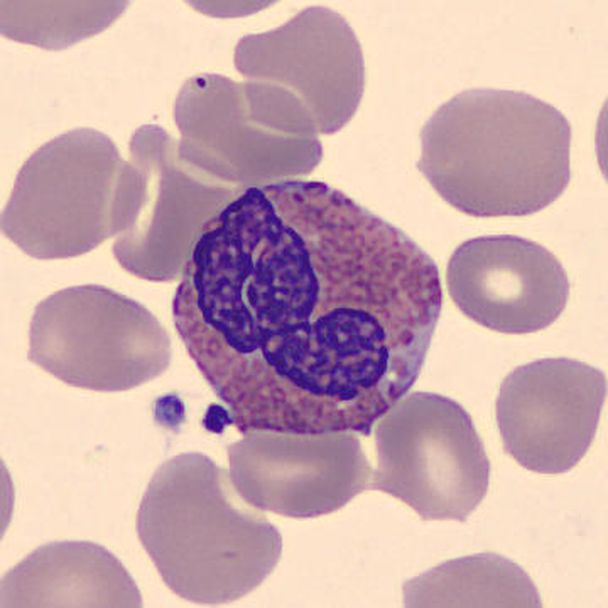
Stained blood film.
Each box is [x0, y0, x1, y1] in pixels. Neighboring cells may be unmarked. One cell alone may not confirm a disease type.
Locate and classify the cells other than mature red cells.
Eosinophil: [169, 176, 446, 436]